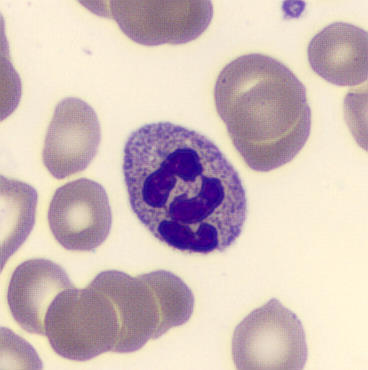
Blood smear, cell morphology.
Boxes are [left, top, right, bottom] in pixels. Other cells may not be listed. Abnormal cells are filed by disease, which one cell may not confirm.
Neutrophil: [119, 119, 251, 259]